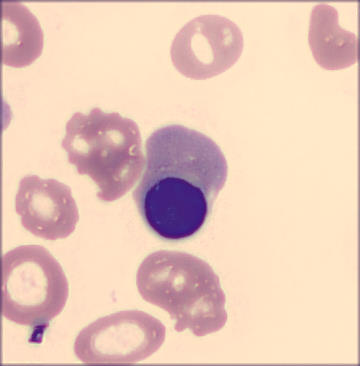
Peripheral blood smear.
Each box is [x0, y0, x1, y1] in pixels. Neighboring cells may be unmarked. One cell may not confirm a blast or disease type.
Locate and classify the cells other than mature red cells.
Erythroblast: [134, 123, 228, 239]